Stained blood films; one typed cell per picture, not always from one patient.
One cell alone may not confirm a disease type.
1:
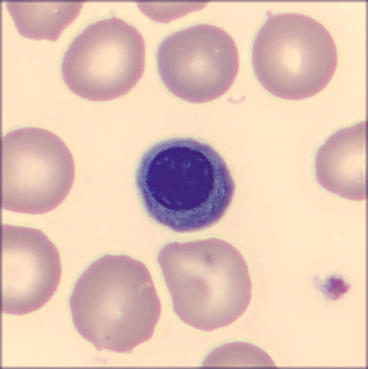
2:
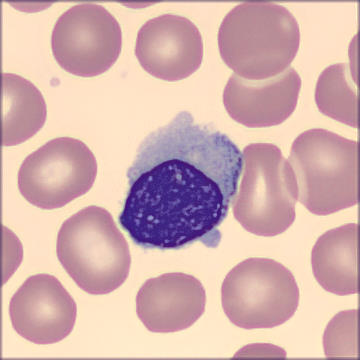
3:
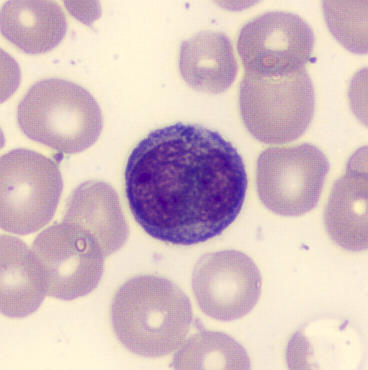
1: erythroblast
2: large granular lymphocyte
3: lymphoblast